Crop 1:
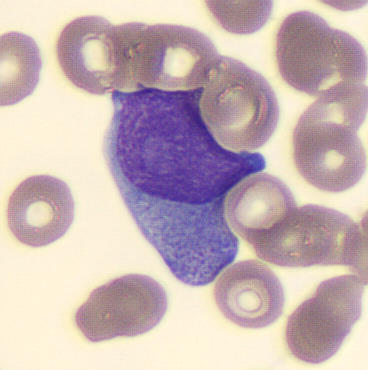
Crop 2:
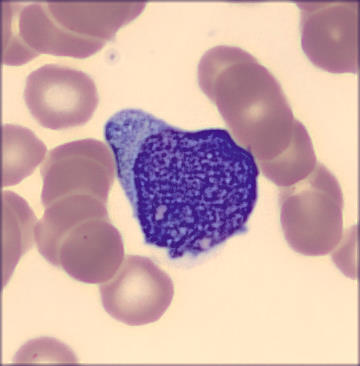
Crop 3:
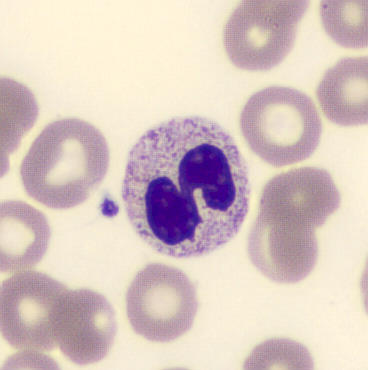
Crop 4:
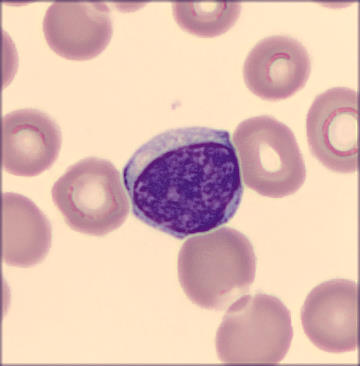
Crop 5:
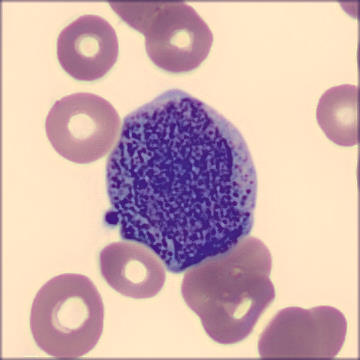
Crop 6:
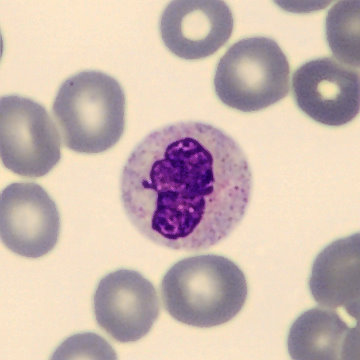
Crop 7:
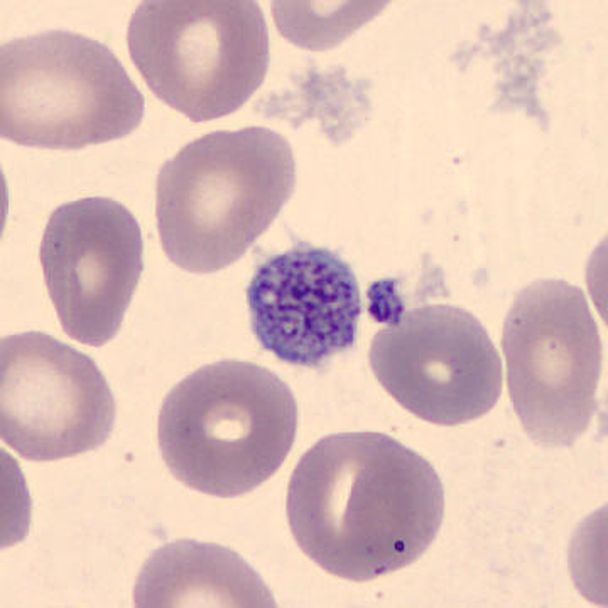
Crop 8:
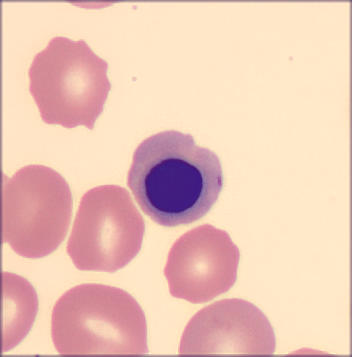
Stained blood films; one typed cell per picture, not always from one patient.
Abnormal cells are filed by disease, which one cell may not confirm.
Crop 1: myeloblast
Crop 2: undifferentiated blast
Crop 3: neutrophil
Crop 4: chronic lymphocytic leukemia cell
Crop 5: acute promyelocytic leukemia (AML-M3) cell
Crop 6: neutrophil
Crop 7: giant platelet
Crop 8: erythroblast